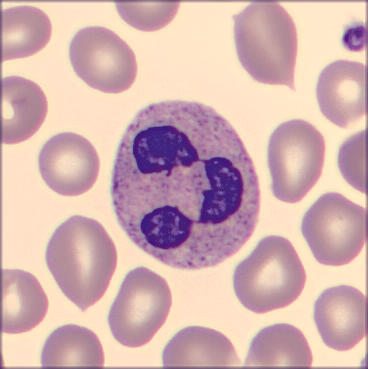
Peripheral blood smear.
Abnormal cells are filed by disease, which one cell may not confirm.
Neutrophil.